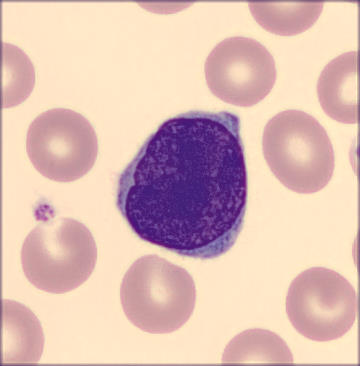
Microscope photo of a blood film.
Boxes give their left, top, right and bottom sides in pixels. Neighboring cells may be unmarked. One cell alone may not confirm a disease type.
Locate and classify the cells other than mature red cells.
Sézary cell: left=115, top=107, right=251, bottom=260